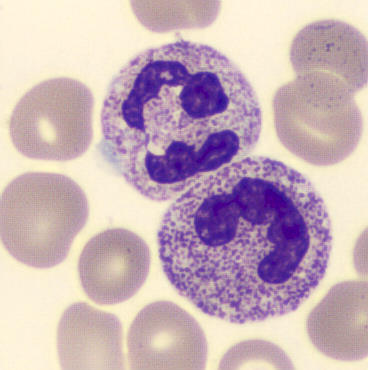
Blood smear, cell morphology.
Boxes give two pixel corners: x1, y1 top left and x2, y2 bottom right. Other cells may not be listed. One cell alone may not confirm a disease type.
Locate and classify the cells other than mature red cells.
Neutrophil: x1=95 y1=38 x2=262 y2=205
Neutrophil: x1=154 y1=154 x2=335 y2=326